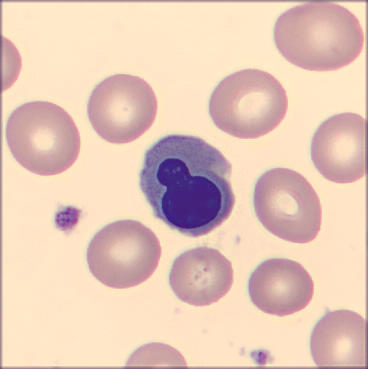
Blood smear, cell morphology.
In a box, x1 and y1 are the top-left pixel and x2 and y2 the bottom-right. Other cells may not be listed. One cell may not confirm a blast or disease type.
Erythroblast: x1=138 y1=132 x2=234 y2=237